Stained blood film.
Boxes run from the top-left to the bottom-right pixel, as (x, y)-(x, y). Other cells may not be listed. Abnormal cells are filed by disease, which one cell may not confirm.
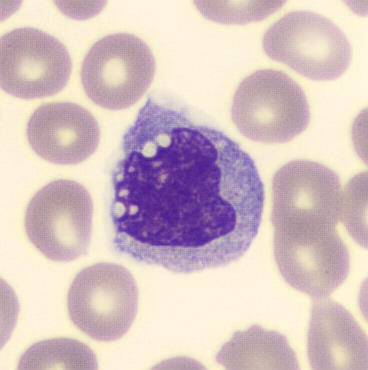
Monocyte: (103, 89)-(267, 276)